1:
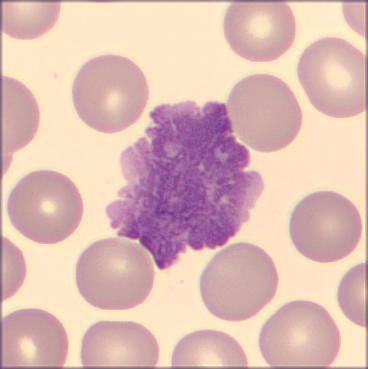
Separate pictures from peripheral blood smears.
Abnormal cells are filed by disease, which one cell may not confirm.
Lysed cell.
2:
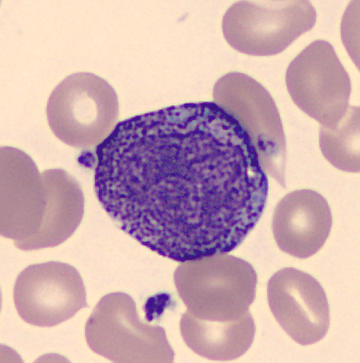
Promyelocyte.